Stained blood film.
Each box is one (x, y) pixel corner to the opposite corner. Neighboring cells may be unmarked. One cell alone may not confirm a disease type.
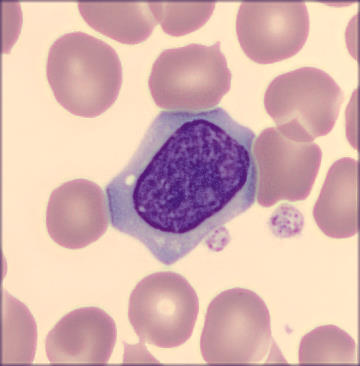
(106, 106) to (257, 263): hyperbasophilic/activated lymphocyte